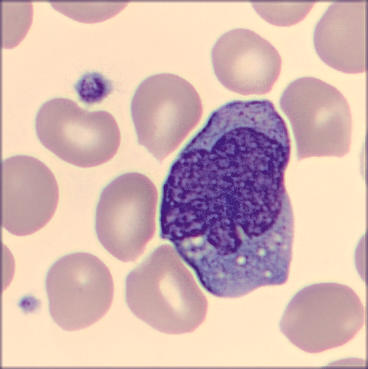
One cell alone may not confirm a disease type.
Peripheral blood smear.
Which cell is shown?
The cell is a monocyte.